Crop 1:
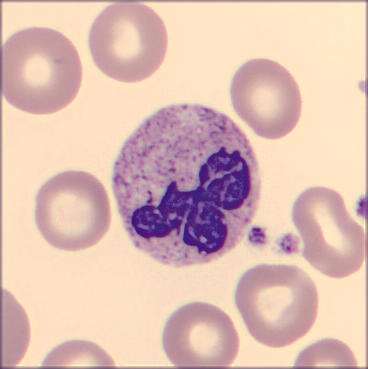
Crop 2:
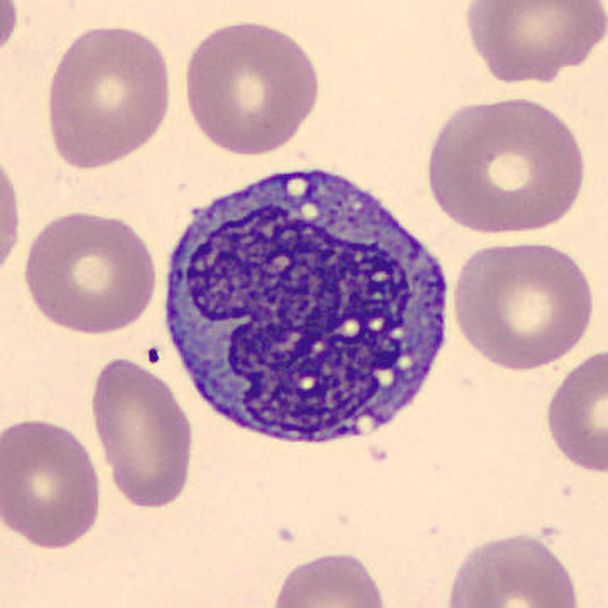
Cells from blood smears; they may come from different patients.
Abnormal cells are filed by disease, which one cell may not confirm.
Crop 1: neutrophil
Crop 2: monoblast